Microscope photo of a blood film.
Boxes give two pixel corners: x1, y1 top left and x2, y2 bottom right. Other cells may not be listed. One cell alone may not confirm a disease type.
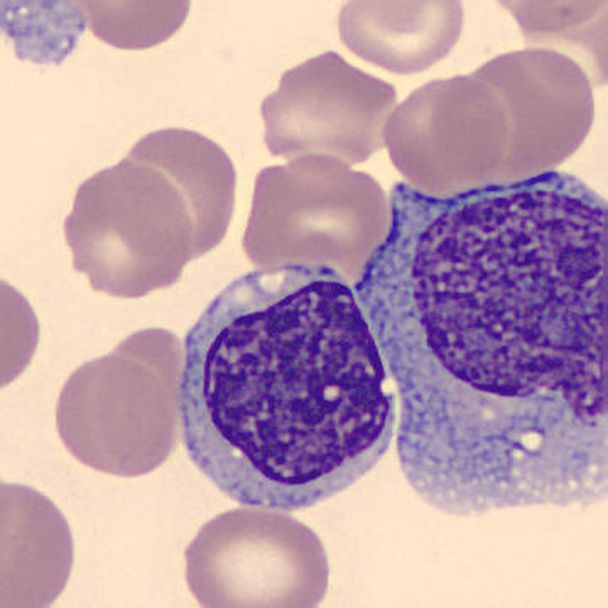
Monoblast: x1=135 y1=248 x2=383 y2=512
Monoblast: x1=353 y1=162 x2=607 y2=520